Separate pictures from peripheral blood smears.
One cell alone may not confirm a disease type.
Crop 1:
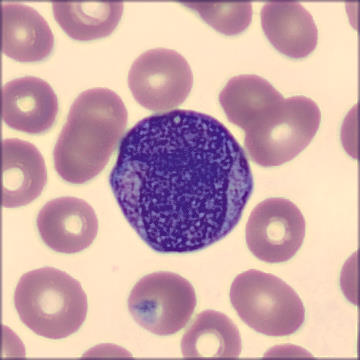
Acute promyelocytic leukemia (AML-M3) cell.
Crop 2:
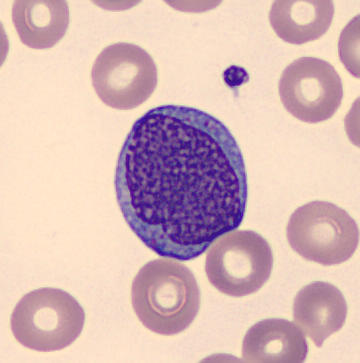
Lymphoblast.